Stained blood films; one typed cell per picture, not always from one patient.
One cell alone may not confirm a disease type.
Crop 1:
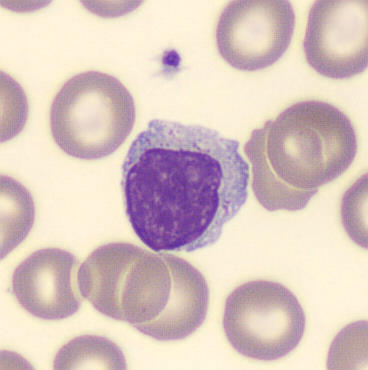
Large granular lymphocyte.
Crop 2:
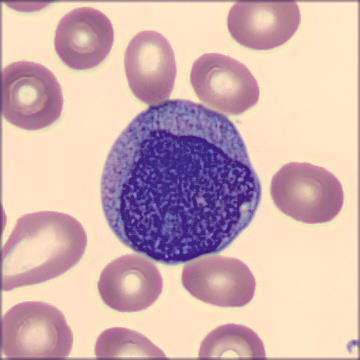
Acute promyelocytic leukemia (AML-M3) cell.
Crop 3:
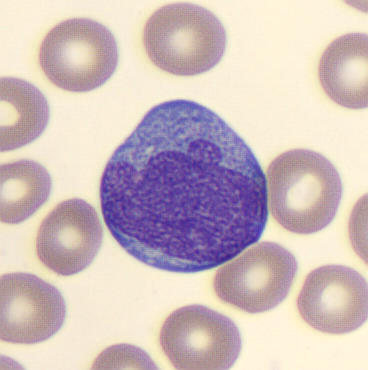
Myeloblast.
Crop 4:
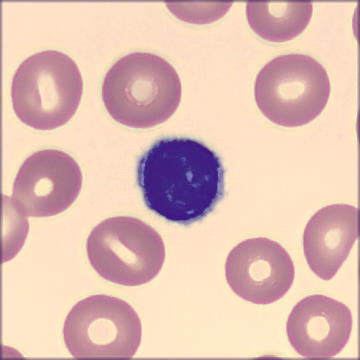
Chronic lymphocytic leukemia cell.
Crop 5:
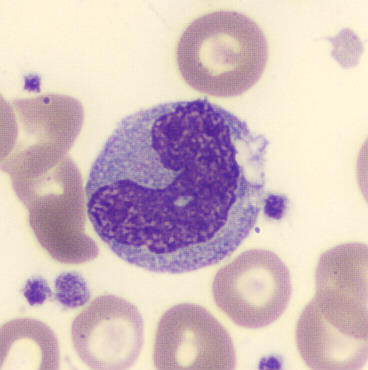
Monocyte.
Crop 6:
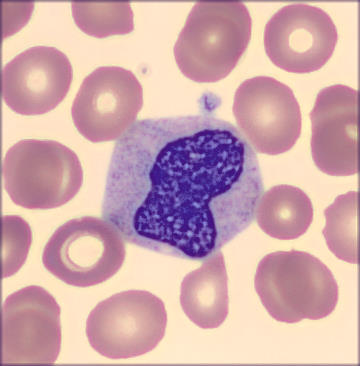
Metamyelocyte.
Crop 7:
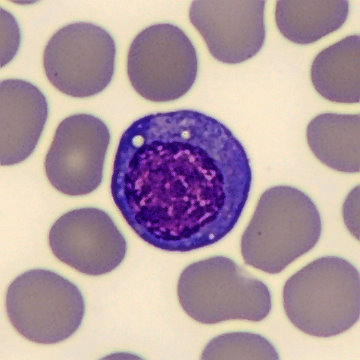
Hyperbasophilic/activated lymphocyte.
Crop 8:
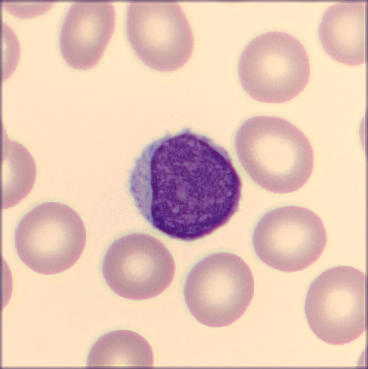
Marginal zone lymphoma cell.